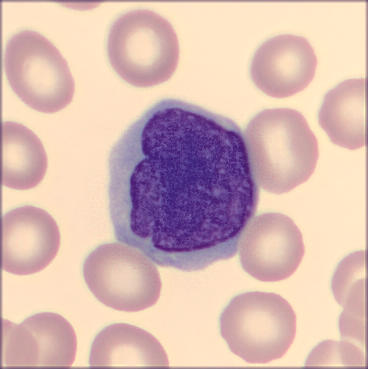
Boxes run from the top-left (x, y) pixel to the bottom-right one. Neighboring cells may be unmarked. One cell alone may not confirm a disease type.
Blood smear, cell morphology.
(104, 98) to (259, 274): Sézary cell